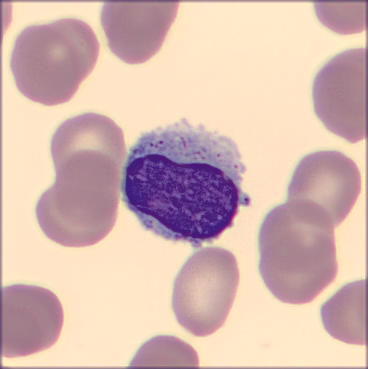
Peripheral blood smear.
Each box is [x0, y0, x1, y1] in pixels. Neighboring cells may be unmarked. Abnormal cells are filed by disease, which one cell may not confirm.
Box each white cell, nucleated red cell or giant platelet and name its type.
Large granular lymphocyte: [121, 120, 246, 245]